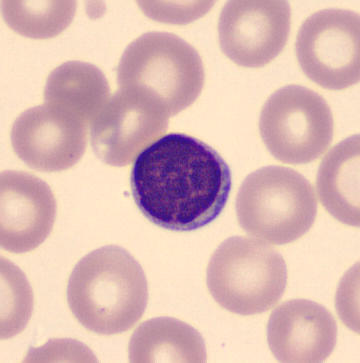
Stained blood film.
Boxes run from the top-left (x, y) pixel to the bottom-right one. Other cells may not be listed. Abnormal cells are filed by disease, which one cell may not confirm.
(129, 132) to (232, 234): chronic lymphocytic leukemia cell